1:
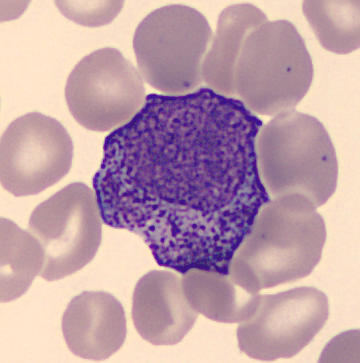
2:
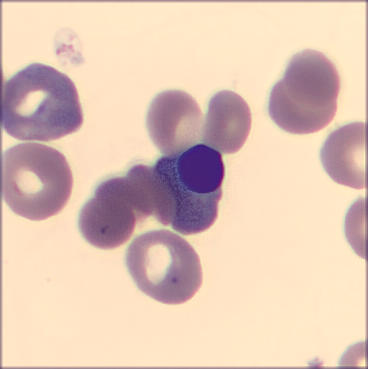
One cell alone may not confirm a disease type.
Cells from blood smears; they may come from different patients.
1: promyelocyte
2: erythroblast